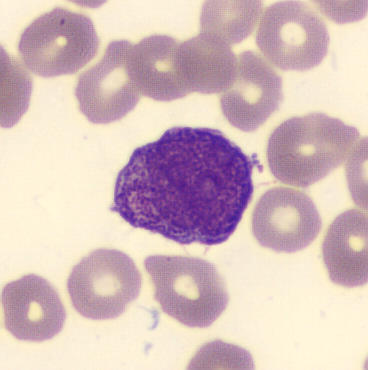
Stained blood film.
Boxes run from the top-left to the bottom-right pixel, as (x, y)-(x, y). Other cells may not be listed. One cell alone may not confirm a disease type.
(108, 123)-(256, 250): acute promyelocytic leukemia (AML-M3) cell